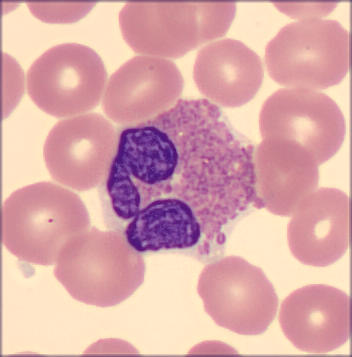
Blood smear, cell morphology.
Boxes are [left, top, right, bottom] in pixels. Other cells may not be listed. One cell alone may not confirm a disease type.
Eosinophil: [101, 97, 259, 265]